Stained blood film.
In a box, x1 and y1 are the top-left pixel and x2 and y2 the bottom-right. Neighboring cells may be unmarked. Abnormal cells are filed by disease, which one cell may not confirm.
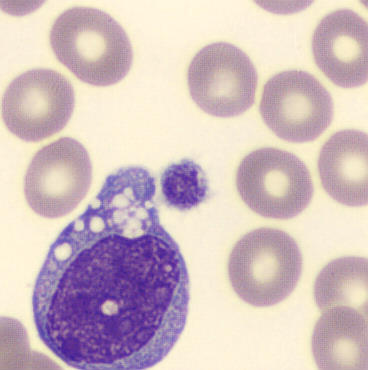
x1=18 y1=157 x2=183 y2=364: monocyte